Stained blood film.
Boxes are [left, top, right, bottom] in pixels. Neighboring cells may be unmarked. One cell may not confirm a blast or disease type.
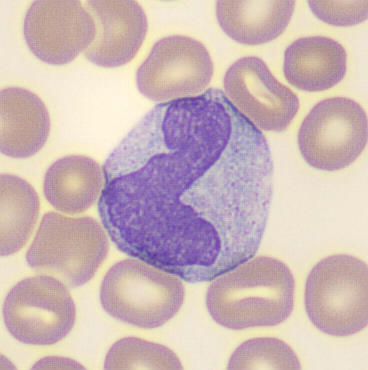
[95, 85, 275, 288]: monocyte